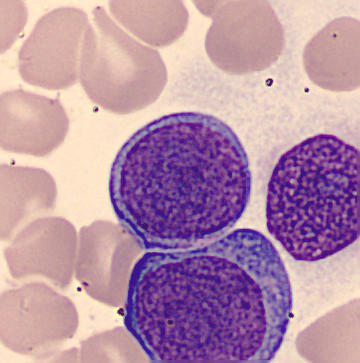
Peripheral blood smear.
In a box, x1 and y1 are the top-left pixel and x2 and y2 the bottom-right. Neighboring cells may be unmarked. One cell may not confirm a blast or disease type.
Monoblast: x1=106 y1=110 x2=251 y2=252
Monoblast: x1=121 y1=227 x2=294 y2=363